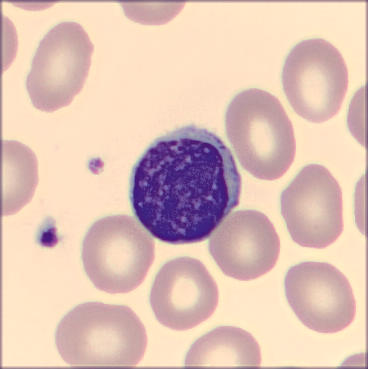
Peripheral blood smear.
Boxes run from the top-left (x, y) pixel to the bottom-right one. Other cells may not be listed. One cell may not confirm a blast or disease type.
Chronic lymphocytic leukemia cell: (128, 122) to (241, 244)